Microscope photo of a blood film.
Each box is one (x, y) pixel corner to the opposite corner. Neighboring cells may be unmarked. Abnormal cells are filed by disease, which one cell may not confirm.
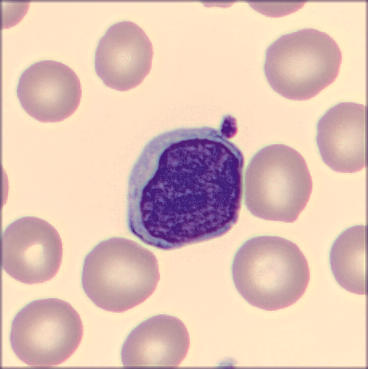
Chronic lymphocytic leukemia cell: (125, 123) to (244, 249)